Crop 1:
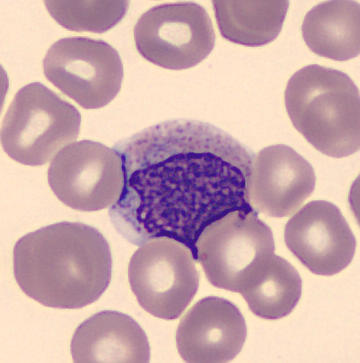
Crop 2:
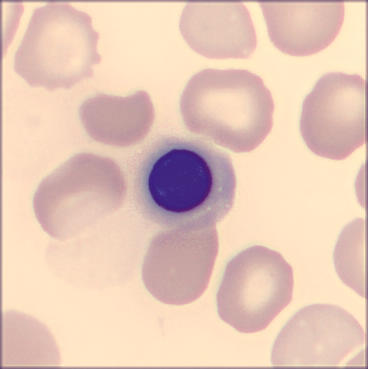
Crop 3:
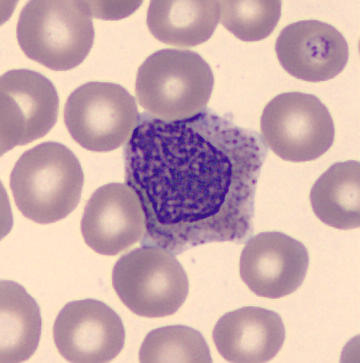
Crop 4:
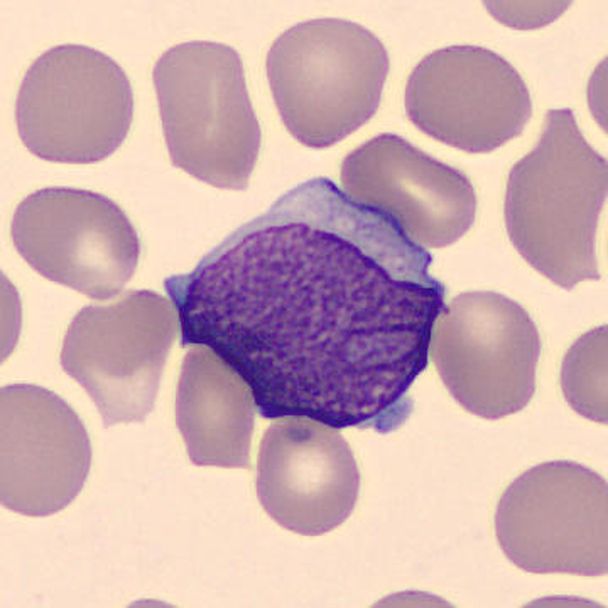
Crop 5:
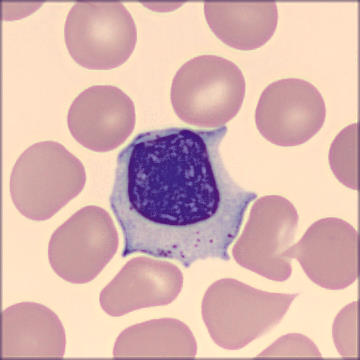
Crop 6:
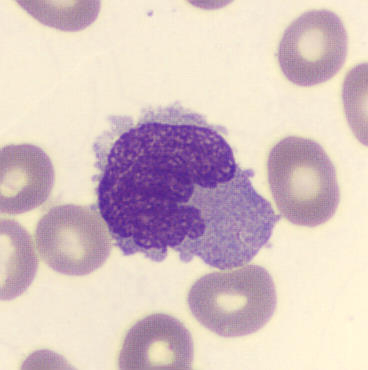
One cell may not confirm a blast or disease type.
Separate pictures from peripheral blood smears.
Crop 1: myelocyte
Crop 2: erythroblast
Crop 3: myelocyte
Crop 4: myeloblast
Crop 5: large granular lymphocyte
Crop 6: monocyte